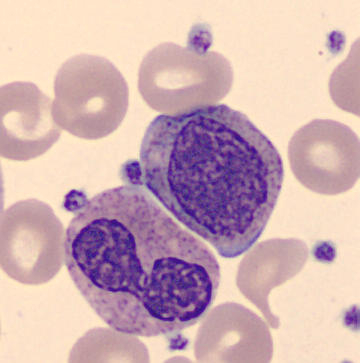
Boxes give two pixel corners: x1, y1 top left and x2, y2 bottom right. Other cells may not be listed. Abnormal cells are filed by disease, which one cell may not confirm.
Blood smear, cell morphology.
Myelocyte: x1=138 y1=101 x2=284 y2=258